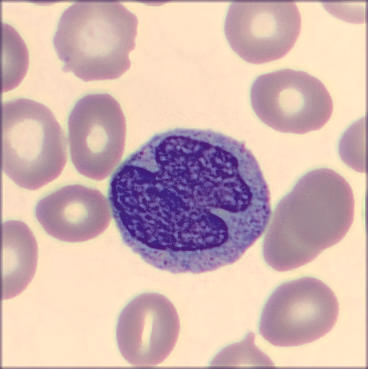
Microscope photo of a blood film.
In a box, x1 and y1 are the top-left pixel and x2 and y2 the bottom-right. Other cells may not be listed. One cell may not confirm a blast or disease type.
Monocyte: x1=105 y1=123 x2=272 y2=276